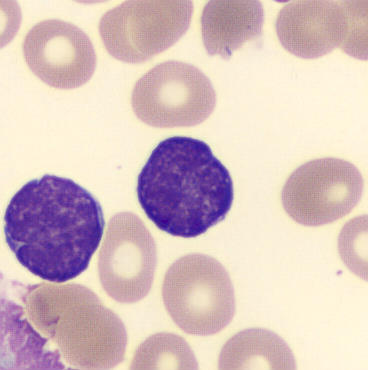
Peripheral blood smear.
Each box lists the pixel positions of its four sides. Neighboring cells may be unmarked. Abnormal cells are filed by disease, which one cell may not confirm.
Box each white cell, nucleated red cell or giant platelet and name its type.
Mantle cell lymphoma cell: left=3, top=172, right=106, bottom=283
Mantle cell lymphoma cell: left=134, top=133, right=236, bottom=240